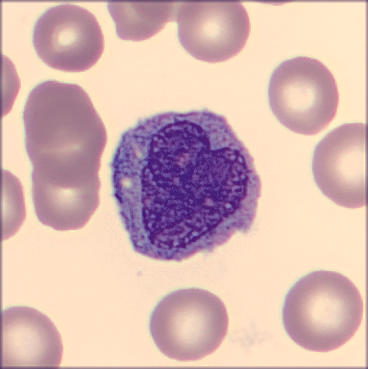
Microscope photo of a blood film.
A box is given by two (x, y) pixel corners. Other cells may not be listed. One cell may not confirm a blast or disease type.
Monocyte: (106, 105)-(260, 261)